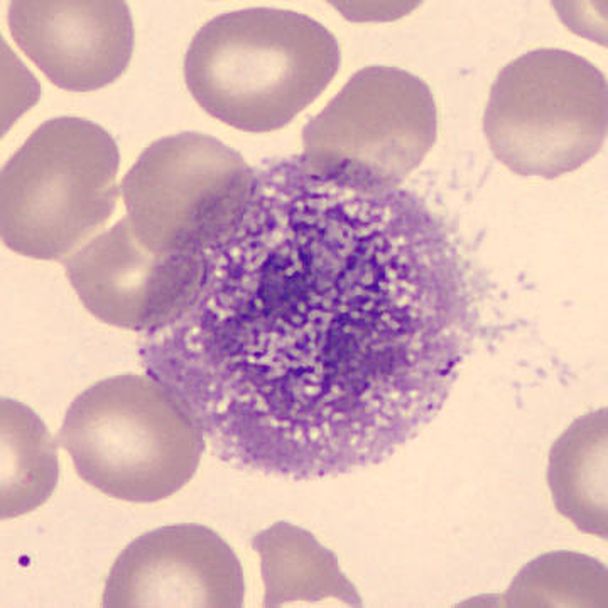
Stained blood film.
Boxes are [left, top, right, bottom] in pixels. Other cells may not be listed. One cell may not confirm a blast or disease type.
Lysed cell: [135, 144, 476, 485]